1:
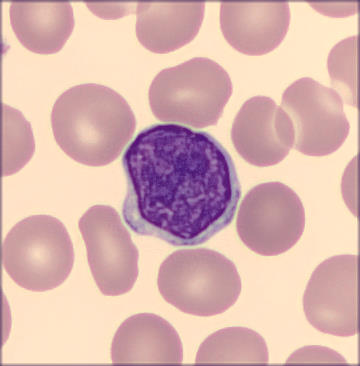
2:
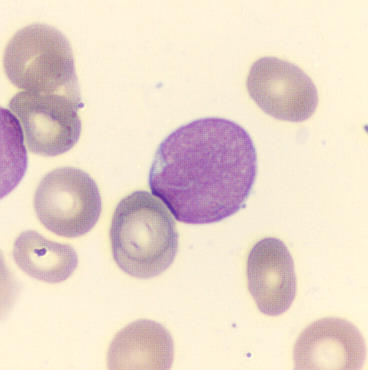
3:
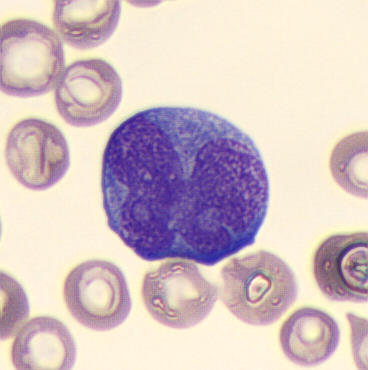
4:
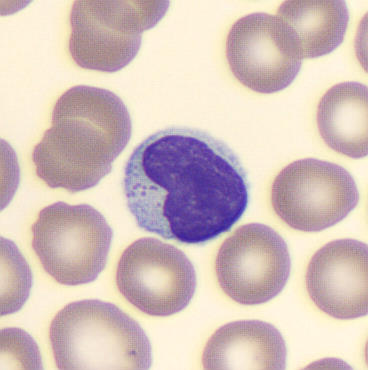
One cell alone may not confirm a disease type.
Cells from blood smears; they may come from different patients.
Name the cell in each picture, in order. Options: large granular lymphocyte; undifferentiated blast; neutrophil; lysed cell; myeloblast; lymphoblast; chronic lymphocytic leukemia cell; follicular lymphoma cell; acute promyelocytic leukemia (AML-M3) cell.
1: chronic lymphocytic leukemia cell
2: lymphoblast
3: acute promyelocytic leukemia (AML-M3) cell
4: large granular lymphocyte